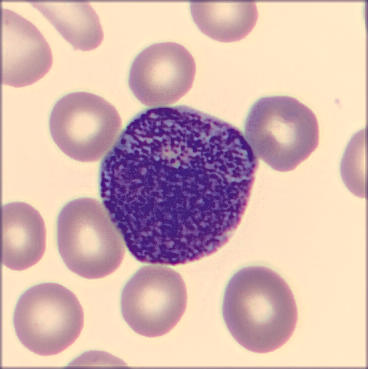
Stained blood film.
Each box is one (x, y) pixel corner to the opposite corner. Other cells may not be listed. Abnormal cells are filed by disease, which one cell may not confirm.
Promyelocyte: (98, 104) to (257, 266)